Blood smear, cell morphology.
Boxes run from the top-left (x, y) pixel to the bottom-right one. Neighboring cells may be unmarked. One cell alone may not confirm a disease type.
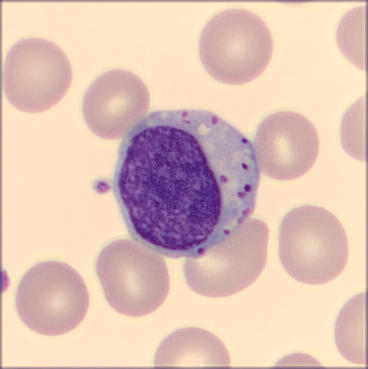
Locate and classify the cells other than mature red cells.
Large granular lymphocyte: (114, 105) to (258, 259)